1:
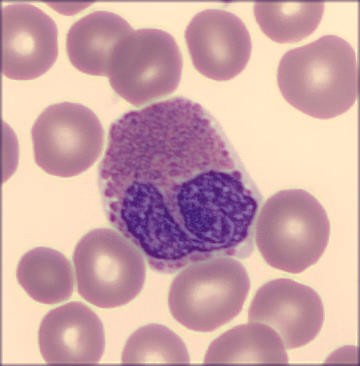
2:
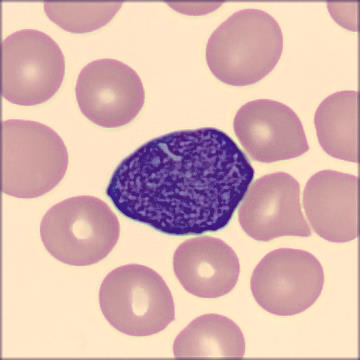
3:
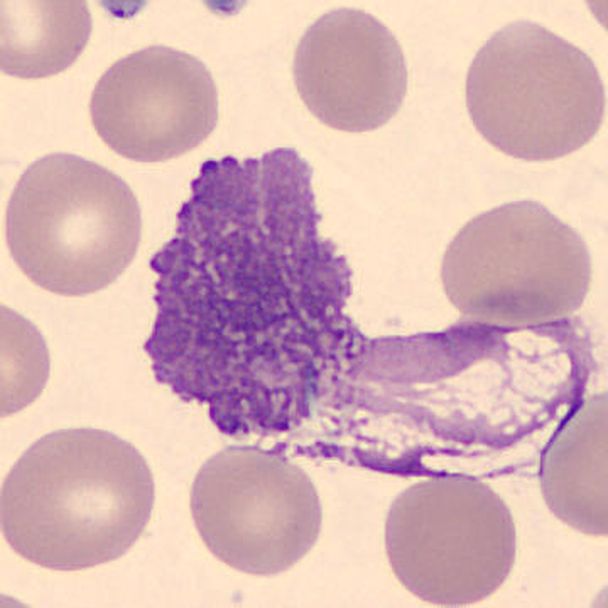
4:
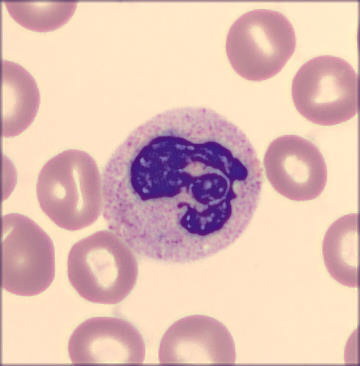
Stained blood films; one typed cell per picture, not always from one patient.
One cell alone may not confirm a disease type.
1: eosinophil
2: undifferentiated blast
3: lysed cell
4: neutrophil